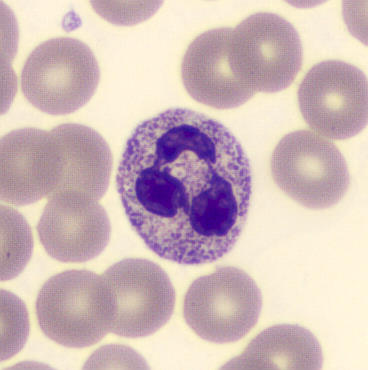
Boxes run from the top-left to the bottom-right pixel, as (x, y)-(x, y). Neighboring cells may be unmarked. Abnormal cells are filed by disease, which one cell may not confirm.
Peripheral blood smear.
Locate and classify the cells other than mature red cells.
Neutrophil: (115, 106)-(256, 267)